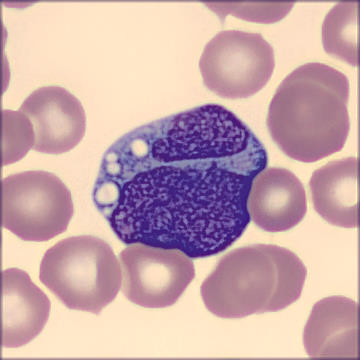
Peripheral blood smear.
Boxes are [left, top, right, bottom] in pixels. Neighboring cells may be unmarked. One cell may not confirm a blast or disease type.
Myeloblast: [91, 103, 264, 261]